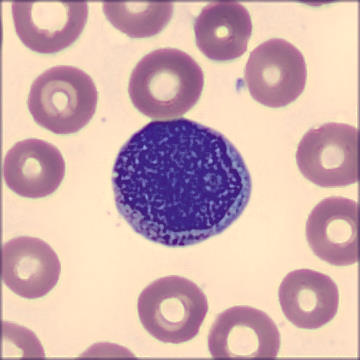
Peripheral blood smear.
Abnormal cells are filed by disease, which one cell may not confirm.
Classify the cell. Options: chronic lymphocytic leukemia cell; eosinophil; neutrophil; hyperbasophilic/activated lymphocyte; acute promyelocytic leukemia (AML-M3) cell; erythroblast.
The cell is an acute promyelocytic leukemia (AML-M3) cell.